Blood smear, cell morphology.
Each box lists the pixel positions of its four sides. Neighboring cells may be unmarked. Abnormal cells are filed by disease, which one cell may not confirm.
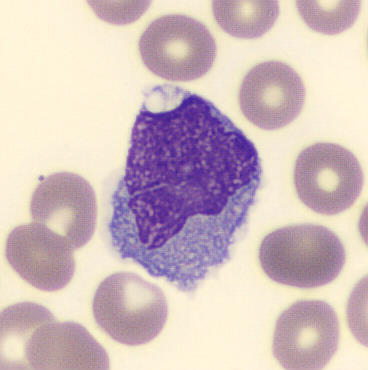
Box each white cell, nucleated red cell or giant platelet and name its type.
Monocyte: left=100, top=82, right=265, bottom=296